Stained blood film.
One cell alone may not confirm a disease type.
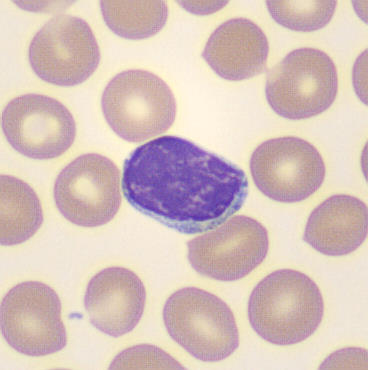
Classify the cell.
Chronic lymphocytic leukemia cell.